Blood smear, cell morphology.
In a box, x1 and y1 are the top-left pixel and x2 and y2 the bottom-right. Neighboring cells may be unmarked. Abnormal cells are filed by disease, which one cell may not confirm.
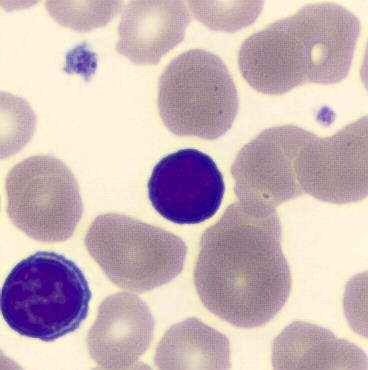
Chronic lymphocytic leukemia cell: x1=1 y1=248 x2=92 y2=341
Chronic lymphocytic leukemia cell: x1=146 y1=144 x2=225 y2=224